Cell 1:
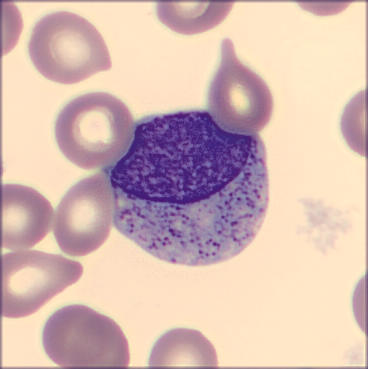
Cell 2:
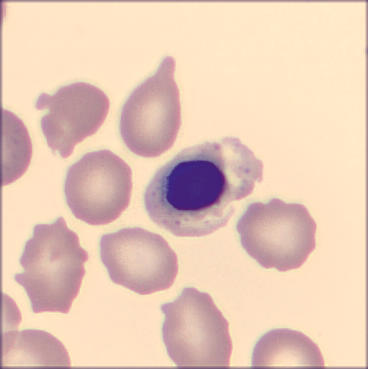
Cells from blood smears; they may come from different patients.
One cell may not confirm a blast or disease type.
Cell 1: myelocyte
Cell 2: erythroblast